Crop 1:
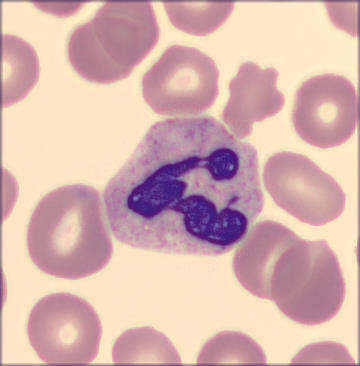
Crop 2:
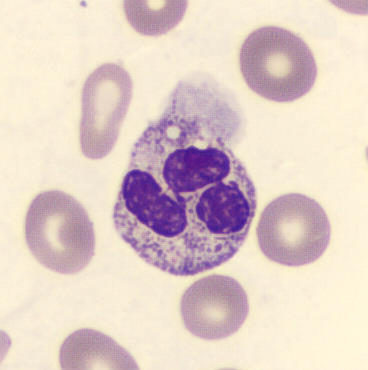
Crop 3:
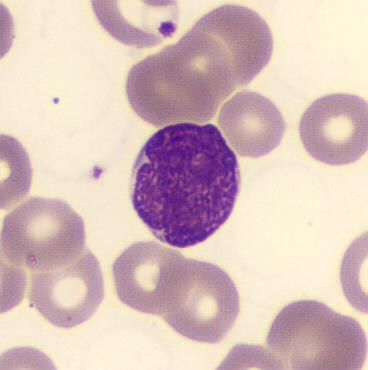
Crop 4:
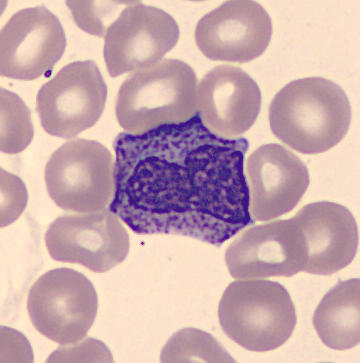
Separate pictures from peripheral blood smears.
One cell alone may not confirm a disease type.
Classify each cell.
Crop 1: neutrophil
Crop 2: neutrophil
Crop 3: myeloblast or monoblast (labeled differently on repeated readings)
Crop 4: metamyelocyte